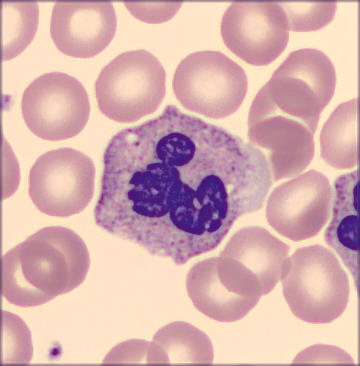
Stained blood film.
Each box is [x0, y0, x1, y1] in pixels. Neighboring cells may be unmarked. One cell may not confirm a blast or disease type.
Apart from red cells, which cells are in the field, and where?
Neutrophil: [92, 105, 267, 265]